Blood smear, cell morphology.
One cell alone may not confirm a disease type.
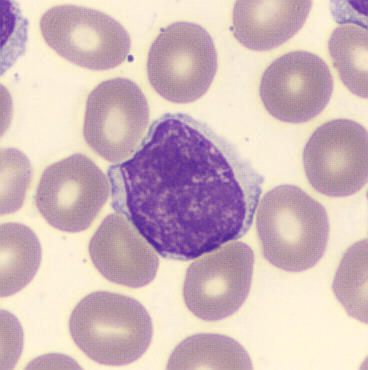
This is a chronic lymphocytic leukemia cell.